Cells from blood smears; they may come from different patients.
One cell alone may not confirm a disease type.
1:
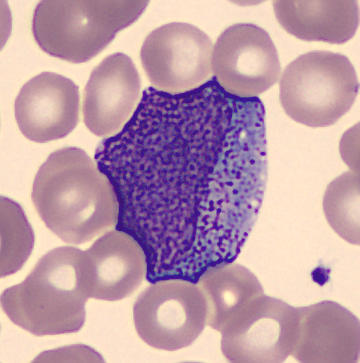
Promyelocyte.
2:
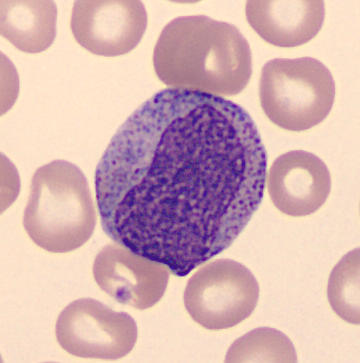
Promyelocyte.
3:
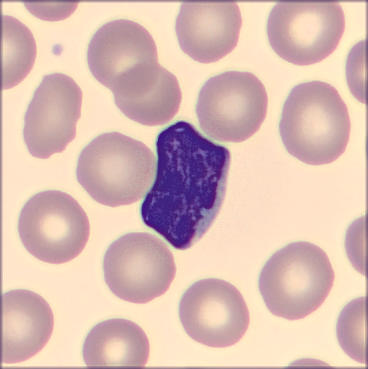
Chronic lymphocytic leukemia cell.